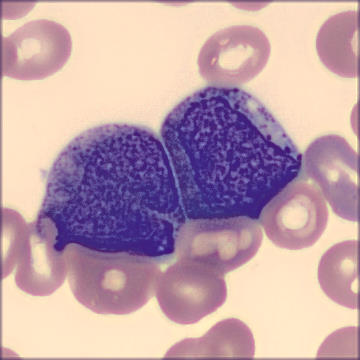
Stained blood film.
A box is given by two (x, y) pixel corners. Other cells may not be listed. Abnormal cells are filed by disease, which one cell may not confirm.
Myeloblast: (36, 120)-(184, 270)
Myeloblast: (159, 85)-(300, 242)